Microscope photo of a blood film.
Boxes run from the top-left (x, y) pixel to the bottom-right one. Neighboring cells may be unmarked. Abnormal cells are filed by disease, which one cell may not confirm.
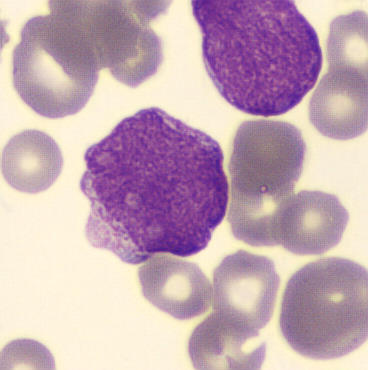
(79, 106) to (230, 266): acute promyelocytic leukemia (AML-M3) cell
(192, 0) to (324, 117): acute promyelocytic leukemia (AML-M3) cell